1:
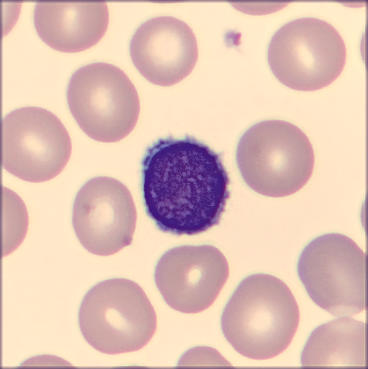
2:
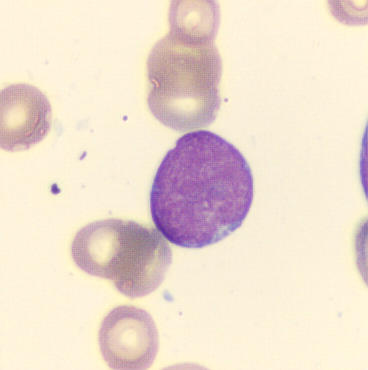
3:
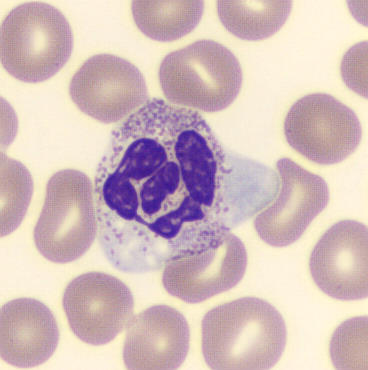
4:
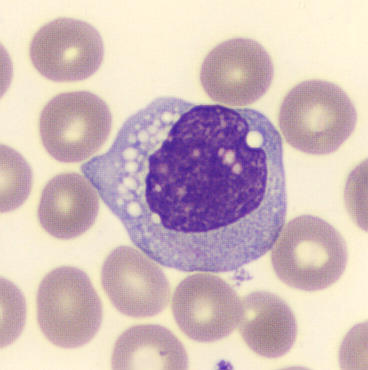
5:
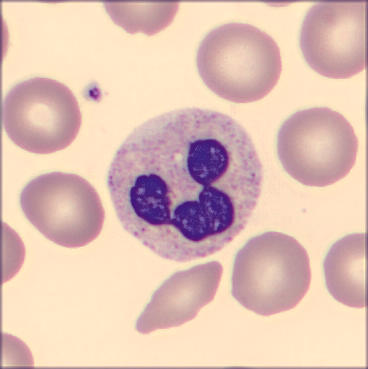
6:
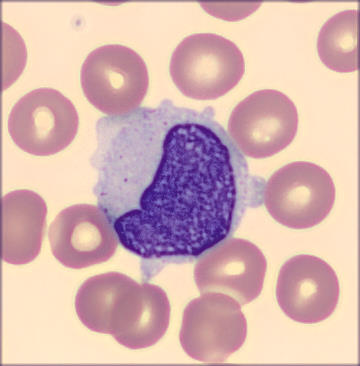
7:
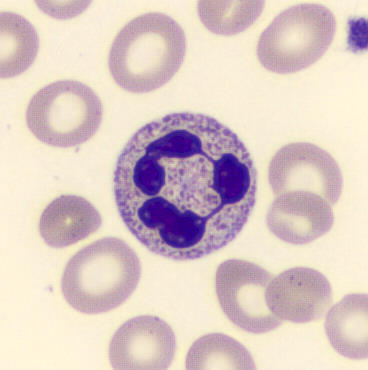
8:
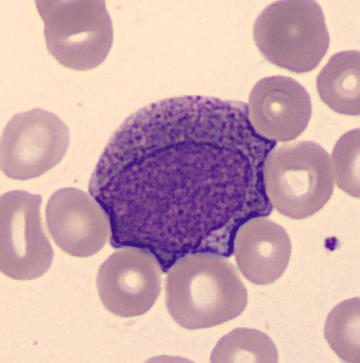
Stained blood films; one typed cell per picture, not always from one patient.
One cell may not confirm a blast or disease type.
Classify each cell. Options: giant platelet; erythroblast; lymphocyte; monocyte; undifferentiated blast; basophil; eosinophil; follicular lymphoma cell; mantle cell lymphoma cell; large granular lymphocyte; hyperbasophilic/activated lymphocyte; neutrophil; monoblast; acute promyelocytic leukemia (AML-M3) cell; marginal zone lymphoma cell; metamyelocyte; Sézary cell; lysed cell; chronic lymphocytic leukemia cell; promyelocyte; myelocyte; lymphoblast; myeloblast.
1: chronic lymphocytic leukemia cell
2: lymphoblast
3: neutrophil
4: monocyte
5: neutrophil
6: marginal zone lymphoma cell
7: neutrophil
8: promyelocyte